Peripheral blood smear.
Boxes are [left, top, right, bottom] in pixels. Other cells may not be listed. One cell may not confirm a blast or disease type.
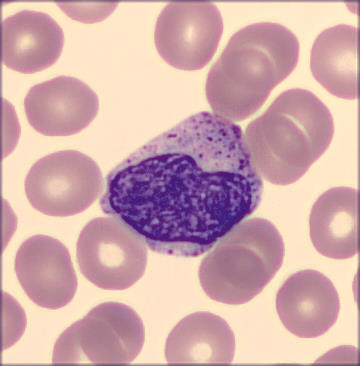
Metamyelocyte: [101, 111, 263, 259]